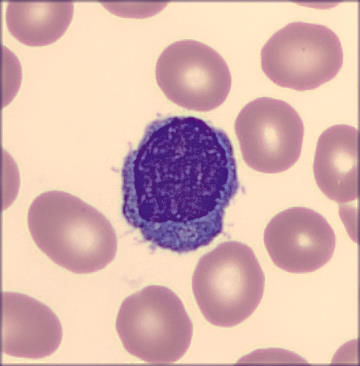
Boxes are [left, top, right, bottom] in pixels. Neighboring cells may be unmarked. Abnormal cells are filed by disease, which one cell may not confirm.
Microscope photo of a blood film.
Hyperbasophilic/activated lymphocyte: [120, 114, 240, 256]